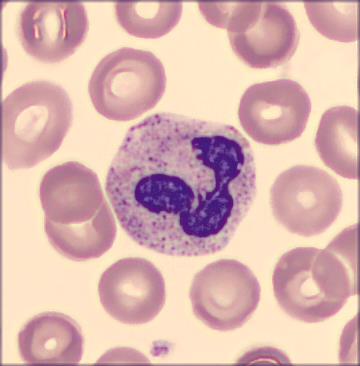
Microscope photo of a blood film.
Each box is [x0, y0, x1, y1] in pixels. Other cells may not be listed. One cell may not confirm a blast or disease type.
[103, 110, 257, 259]: neutrophil